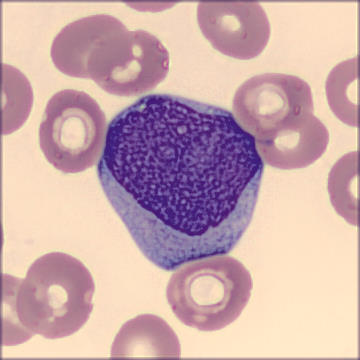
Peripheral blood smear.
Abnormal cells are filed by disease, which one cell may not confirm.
Undifferentiated blast.